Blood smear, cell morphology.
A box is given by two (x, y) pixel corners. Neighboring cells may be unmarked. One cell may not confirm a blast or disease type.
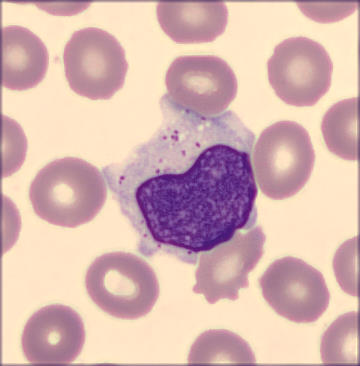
Large granular lymphocyte: (113, 109)-(261, 268)